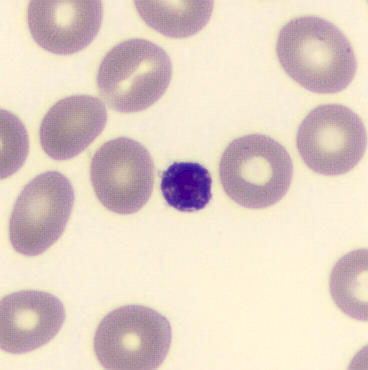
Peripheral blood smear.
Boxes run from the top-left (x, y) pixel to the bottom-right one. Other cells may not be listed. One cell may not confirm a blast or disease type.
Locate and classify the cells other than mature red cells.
Giant platelet: (149, 145) to (229, 217)